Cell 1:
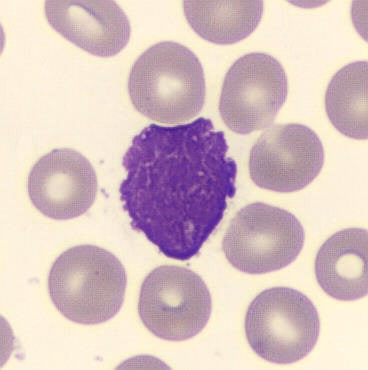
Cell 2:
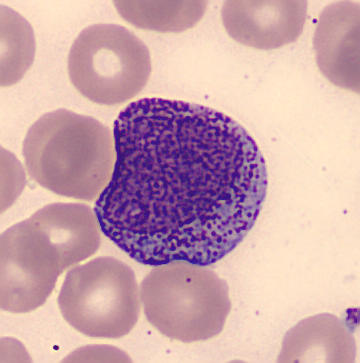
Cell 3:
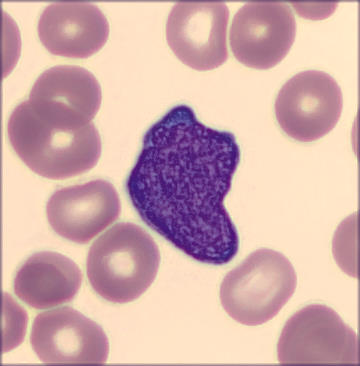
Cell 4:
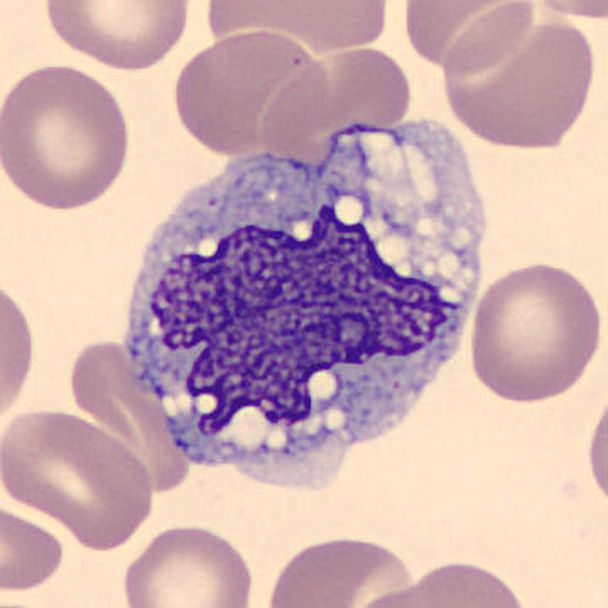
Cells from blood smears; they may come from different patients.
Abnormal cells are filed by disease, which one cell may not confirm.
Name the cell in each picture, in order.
Cell 1: lysed cell
Cell 2: promyelocyte
Cell 3: lymphoblast
Cell 4: monocyte